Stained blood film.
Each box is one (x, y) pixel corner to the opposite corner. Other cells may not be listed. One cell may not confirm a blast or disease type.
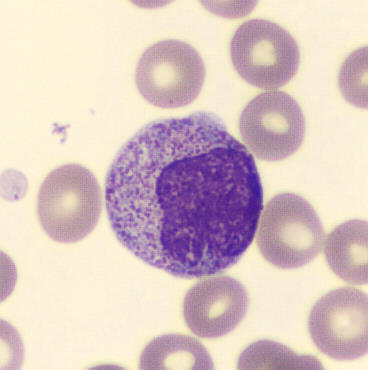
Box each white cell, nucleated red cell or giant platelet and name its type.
Myelocyte: (101, 110) to (267, 279)